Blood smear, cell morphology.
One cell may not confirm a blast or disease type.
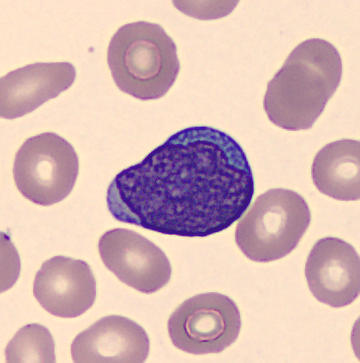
Cell type: lymphoblast.